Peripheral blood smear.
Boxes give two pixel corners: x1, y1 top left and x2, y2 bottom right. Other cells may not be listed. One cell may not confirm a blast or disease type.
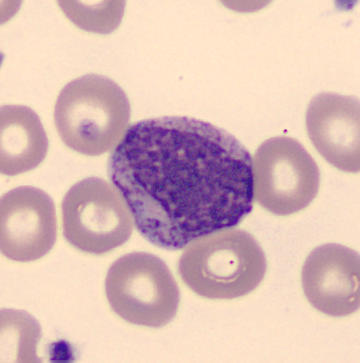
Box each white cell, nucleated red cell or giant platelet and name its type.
Myelocyte: x1=107 y1=113 x2=255 y2=251